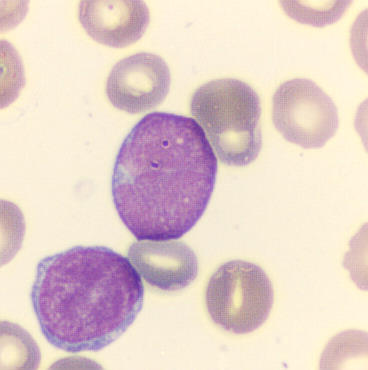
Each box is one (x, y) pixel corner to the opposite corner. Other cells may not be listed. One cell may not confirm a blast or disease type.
Blood smear, cell morphology.
Lymphoblast: (31, 244) to (144, 356)
Lymphoblast: (108, 109) to (219, 242)